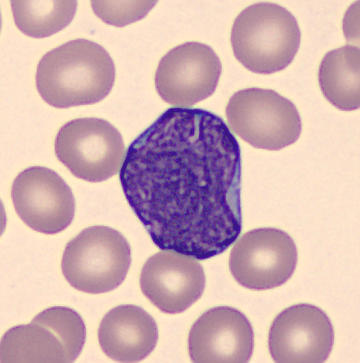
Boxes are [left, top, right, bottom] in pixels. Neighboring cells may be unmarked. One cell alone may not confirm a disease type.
Blood smear, cell morphology.
Lymphoblast: [117, 105, 244, 260]